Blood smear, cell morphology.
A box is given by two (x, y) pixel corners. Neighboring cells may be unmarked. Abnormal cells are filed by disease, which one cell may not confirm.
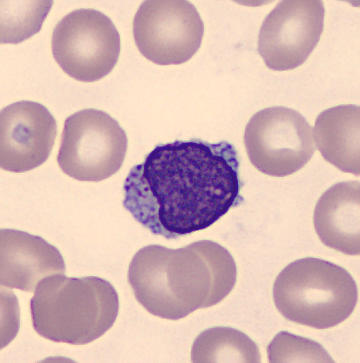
Large granular lymphocyte: (122, 134)-(242, 239)